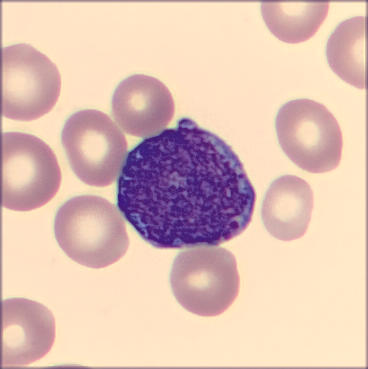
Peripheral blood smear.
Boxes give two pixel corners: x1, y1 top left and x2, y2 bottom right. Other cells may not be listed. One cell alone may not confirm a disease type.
Myeloblast: x1=115 y1=116 x2=256 y2=251